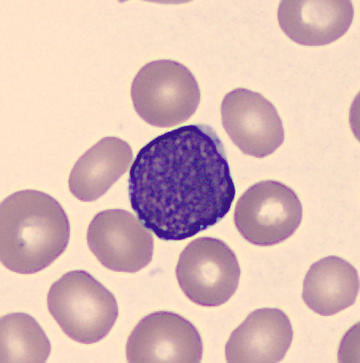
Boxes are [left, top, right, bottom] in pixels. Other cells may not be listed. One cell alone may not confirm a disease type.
Stained blood film.
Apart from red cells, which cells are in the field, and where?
Lymphoblast: [126, 121, 236, 242]